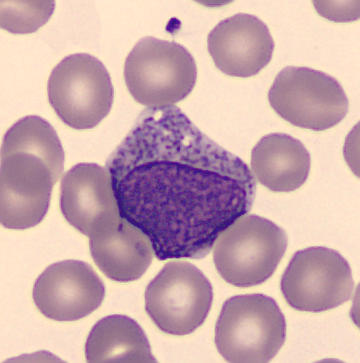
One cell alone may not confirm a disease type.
Blood smear, cell morphology.
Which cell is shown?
This is a myelocyte.